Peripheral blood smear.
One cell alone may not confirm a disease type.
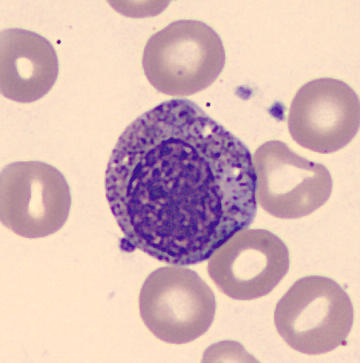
The cell is a myelocyte.